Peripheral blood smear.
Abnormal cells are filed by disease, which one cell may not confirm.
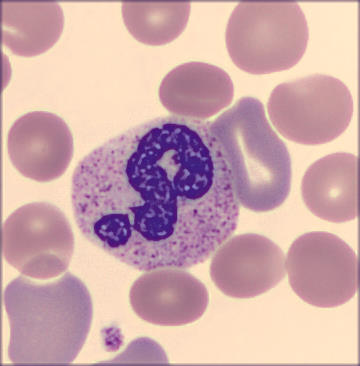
Classified as a neutrophil.